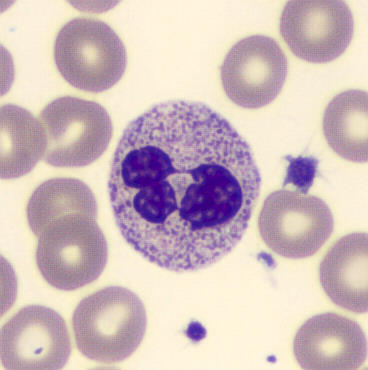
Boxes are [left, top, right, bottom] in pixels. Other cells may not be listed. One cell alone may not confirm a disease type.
Blood smear, cell morphology.
[104, 99, 262, 275]: neutrophil